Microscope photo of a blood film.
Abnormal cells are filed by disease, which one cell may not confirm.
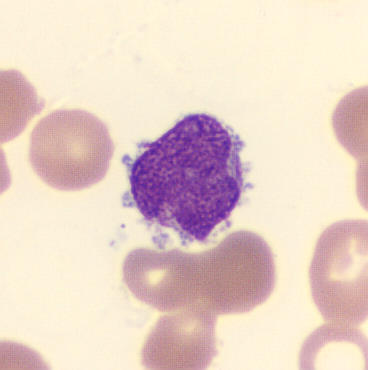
This is an acute promyelocytic leukemia (AML-M3) cell.